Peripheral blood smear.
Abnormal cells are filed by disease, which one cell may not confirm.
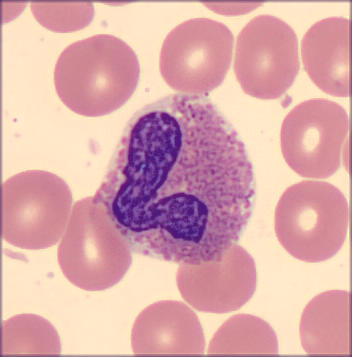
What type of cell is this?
Eosinophil.